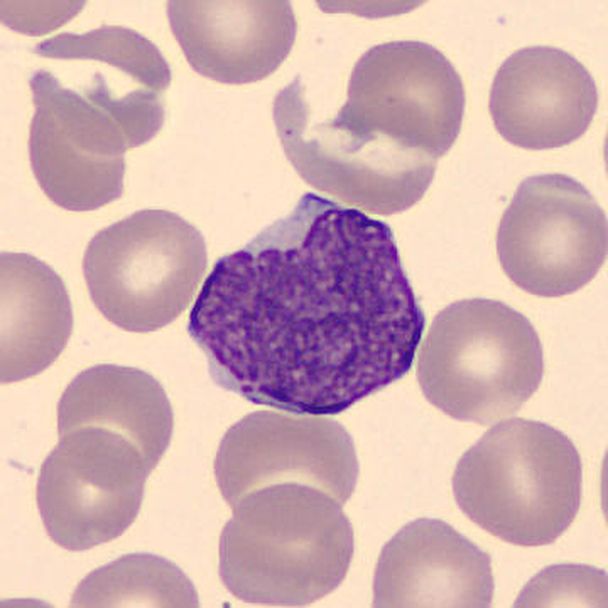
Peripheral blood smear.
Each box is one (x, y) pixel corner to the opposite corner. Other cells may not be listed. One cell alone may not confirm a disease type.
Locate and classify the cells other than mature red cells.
Follicular lymphoma cell: (186, 191) to (429, 422)